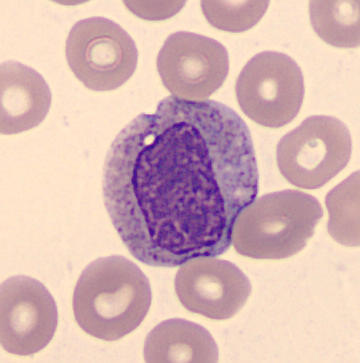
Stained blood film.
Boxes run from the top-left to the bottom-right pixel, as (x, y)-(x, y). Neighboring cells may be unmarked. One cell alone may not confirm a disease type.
(100, 92)-(258, 268): myelocyte